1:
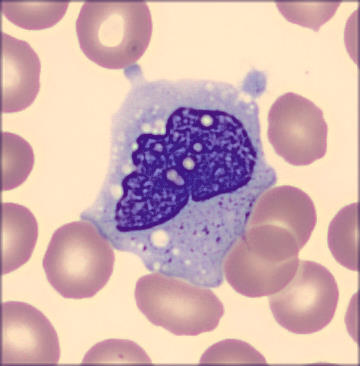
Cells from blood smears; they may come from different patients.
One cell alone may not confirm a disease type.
Monocyte.
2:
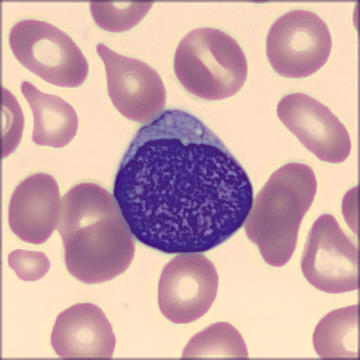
Undifferentiated blast.